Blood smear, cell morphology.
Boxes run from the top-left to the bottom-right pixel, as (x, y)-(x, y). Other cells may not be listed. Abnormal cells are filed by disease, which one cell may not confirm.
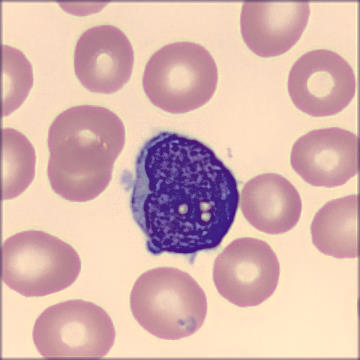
(128, 128)-(239, 255): undifferentiated blast